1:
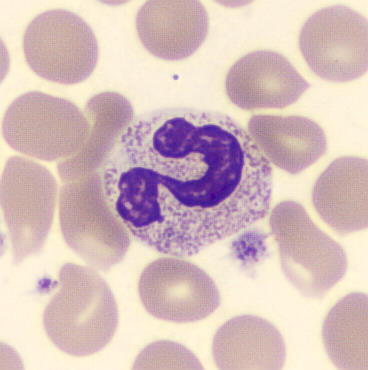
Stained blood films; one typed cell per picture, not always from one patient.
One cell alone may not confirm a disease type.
Neutrophil.
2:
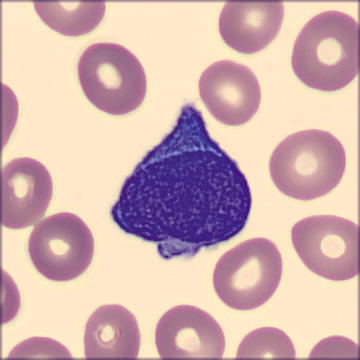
Acute promyelocytic leukemia (AML-M3) cell.
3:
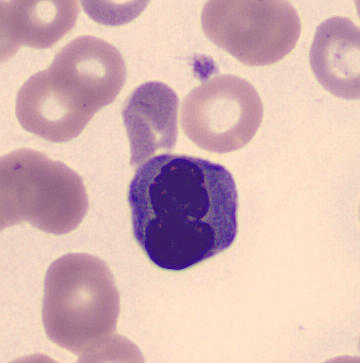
Erythroblast.
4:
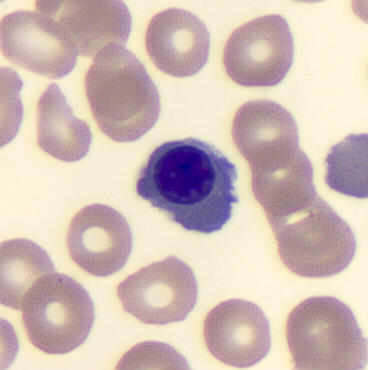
Erythroblast.
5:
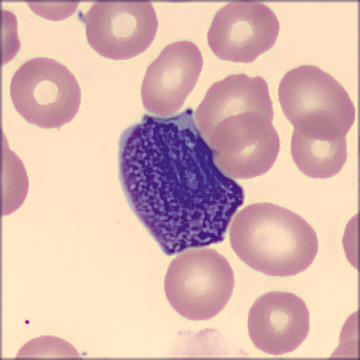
Undifferentiated blast.
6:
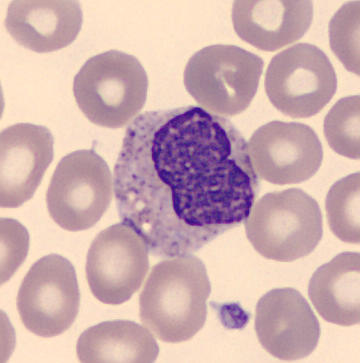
Metamyelocyte.